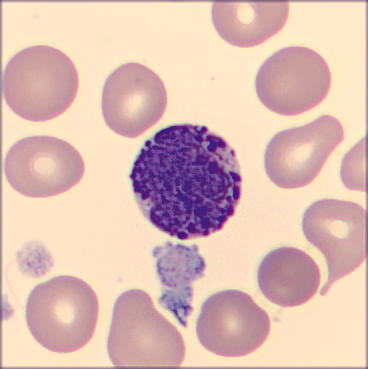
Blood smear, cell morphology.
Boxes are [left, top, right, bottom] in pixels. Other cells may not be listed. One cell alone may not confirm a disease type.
[128, 120, 243, 240]: basophil